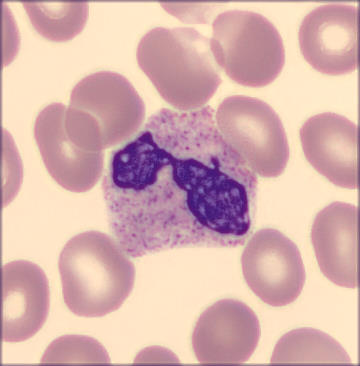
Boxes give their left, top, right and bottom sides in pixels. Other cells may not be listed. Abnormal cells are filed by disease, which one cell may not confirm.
Stained blood film.
Neutrophil: left=101, top=104, right=257, bottom=257